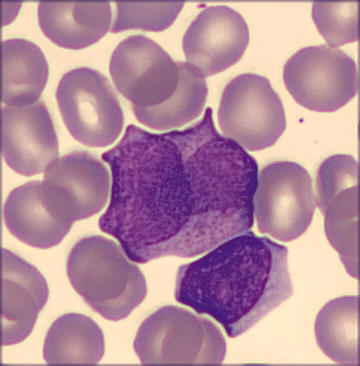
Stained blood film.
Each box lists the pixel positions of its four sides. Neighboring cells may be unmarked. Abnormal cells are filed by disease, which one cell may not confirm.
Acute promyelocytic leukemia (AML-M3) cell: left=96, top=116, right=258, bottom=262
Lymphocyte: left=149, top=234, right=275, bottom=319